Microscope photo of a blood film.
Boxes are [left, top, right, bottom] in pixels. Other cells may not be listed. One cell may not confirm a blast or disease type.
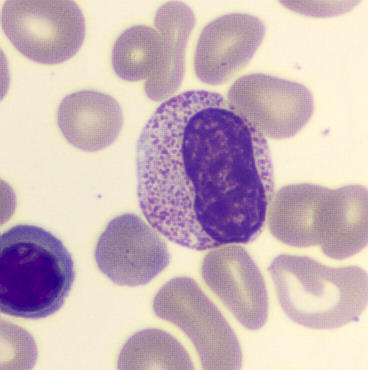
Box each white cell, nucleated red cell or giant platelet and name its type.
Erythroblast: [1, 217, 62, 311]
Metamyelocyte: [131, 88, 276, 253]